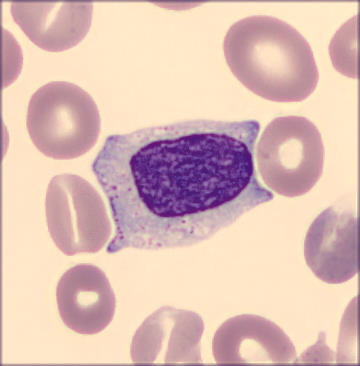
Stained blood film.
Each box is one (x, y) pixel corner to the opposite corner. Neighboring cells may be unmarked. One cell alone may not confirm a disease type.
Large granular lymphocyte: (94, 116) to (269, 253)